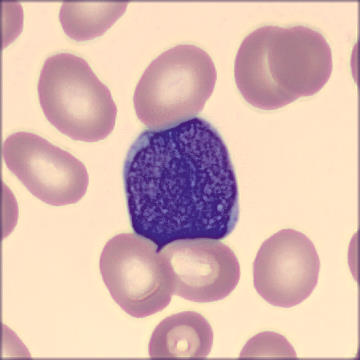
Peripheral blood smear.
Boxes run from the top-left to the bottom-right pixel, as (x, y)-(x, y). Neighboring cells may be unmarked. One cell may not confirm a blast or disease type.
Undifferentiated blast: (121, 115)-(241, 250)